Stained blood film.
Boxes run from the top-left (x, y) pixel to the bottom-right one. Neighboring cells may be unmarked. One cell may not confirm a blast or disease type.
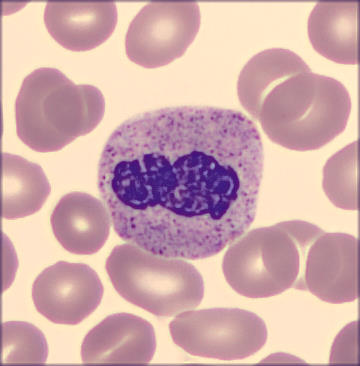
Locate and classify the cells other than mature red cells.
Neutrophil: (97, 101) to (266, 260)